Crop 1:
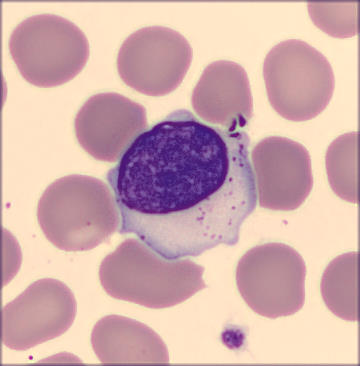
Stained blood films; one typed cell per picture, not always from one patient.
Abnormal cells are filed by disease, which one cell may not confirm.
Large granular lymphocyte.
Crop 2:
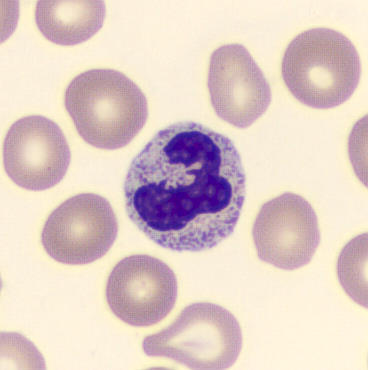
Neutrophil.
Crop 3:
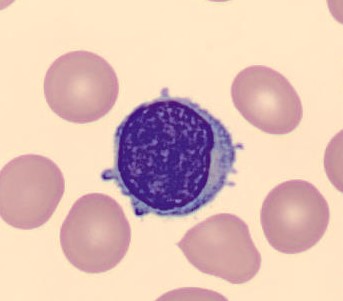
Lymphocyte.
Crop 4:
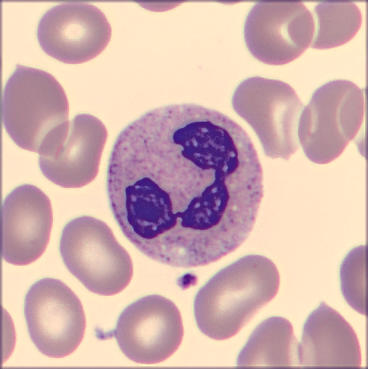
Neutrophil.
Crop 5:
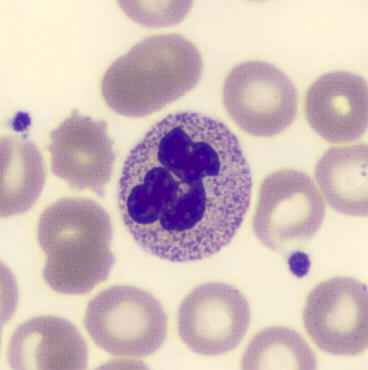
Neutrophil.
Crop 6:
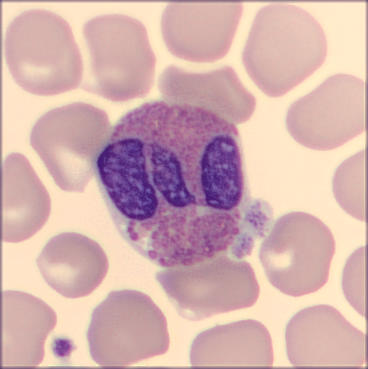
Eosinophil.